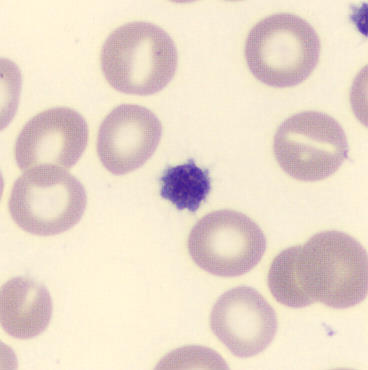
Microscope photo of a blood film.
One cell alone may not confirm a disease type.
Classified as a giant platelet.